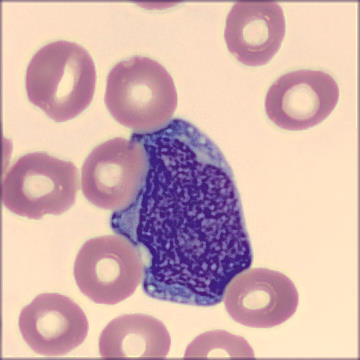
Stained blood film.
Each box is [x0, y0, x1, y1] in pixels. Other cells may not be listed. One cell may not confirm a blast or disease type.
[109, 116, 254, 307]: undifferentiated blast